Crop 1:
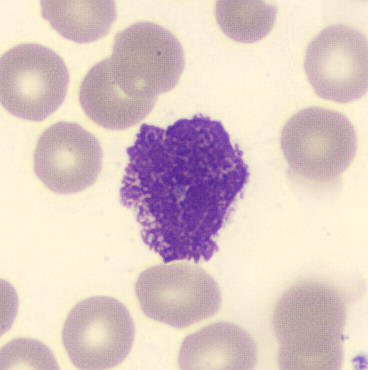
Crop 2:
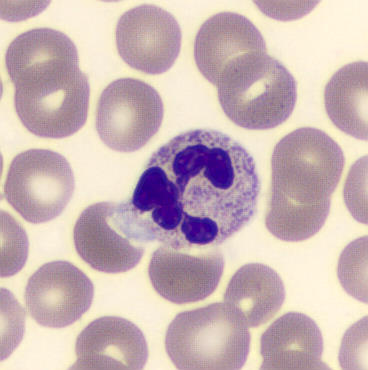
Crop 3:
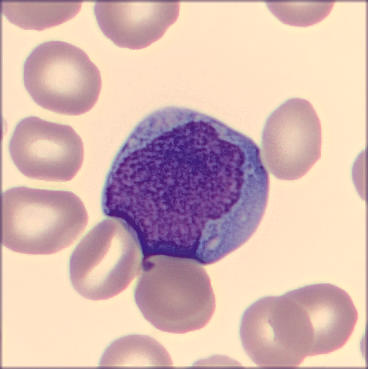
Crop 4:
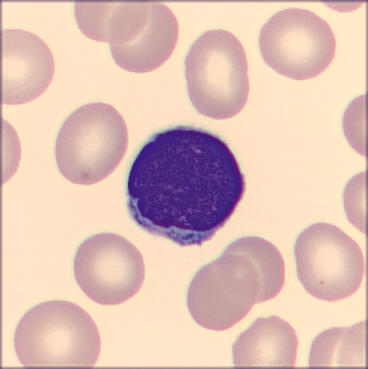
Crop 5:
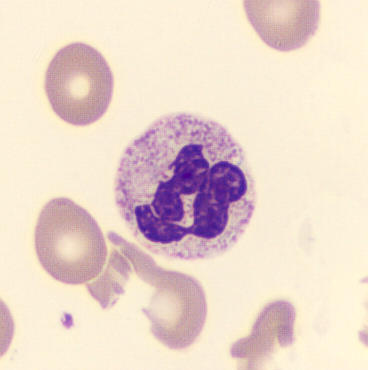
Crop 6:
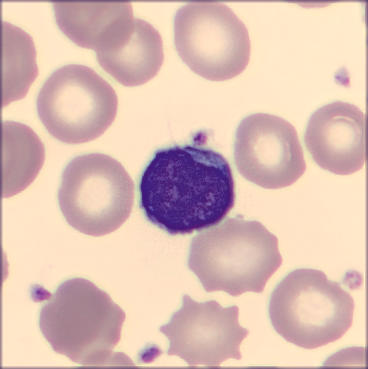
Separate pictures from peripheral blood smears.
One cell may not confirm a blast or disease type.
Crop 1: lysed cell
Crop 2: neutrophil
Crop 3: myeloblast
Crop 4: Sézary cell
Crop 5: neutrophil
Crop 6: lymphocyte